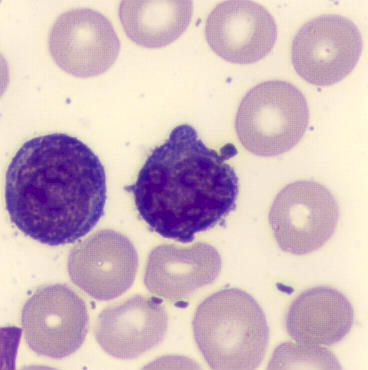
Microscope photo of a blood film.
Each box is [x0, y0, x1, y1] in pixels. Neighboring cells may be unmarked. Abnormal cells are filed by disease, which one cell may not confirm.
[2, 129, 110, 248]: lymphoblast
[130, 122, 240, 243]: lymphoblast